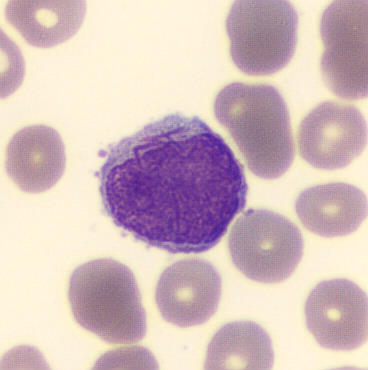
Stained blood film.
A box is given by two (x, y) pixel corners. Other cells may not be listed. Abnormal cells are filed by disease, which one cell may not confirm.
Acute promyelocytic leukemia (AML-M3) cell: (96, 111)-(249, 256)